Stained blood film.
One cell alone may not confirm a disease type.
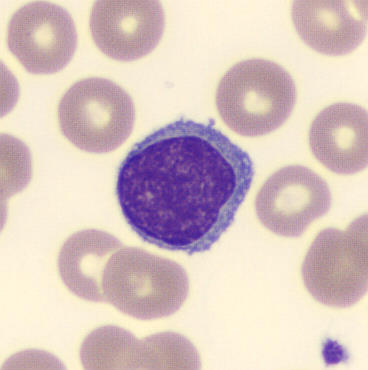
Marginal zone lymphoma cell.